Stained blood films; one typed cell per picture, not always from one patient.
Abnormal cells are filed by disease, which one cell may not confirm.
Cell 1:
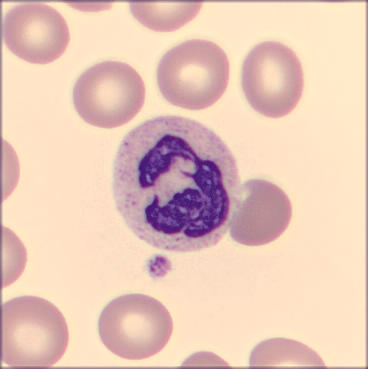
Neutrophil.
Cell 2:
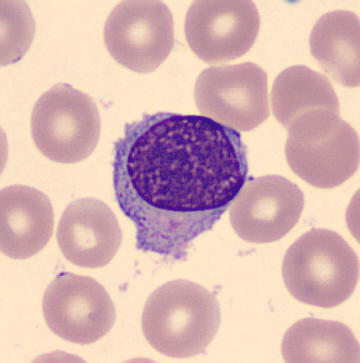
Hyperbasophilic/activated lymphocyte.
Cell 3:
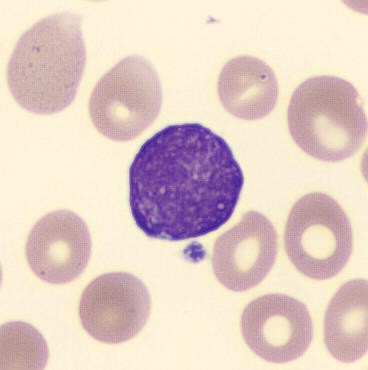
Mantle cell lymphoma cell.